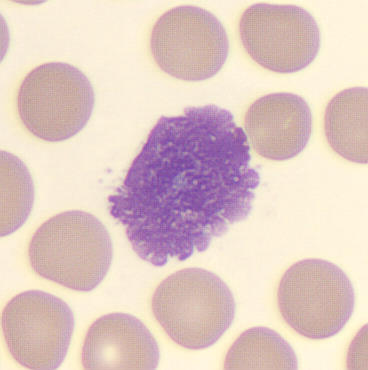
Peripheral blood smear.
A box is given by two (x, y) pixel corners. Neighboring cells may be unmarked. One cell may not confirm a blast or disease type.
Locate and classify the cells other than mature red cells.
Lysed cell: (108, 105)-(259, 266)